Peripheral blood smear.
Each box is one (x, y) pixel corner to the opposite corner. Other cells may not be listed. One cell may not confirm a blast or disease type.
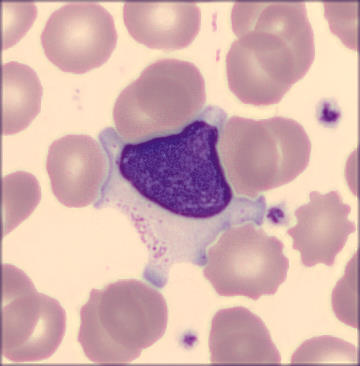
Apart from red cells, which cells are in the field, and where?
Large granular lymphocyte: (104, 102) to (232, 285)